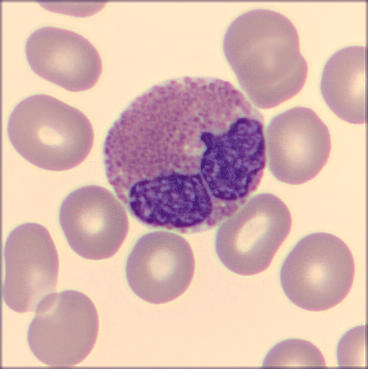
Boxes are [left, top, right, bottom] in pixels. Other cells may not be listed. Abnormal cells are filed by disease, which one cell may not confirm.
Microscope photo of a blood film.
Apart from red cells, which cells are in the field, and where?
Eosinophil: [100, 74, 267, 233]